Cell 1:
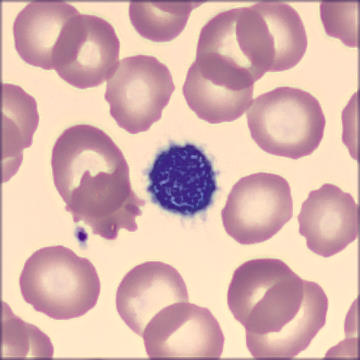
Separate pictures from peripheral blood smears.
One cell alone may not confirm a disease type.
Giant platelet.
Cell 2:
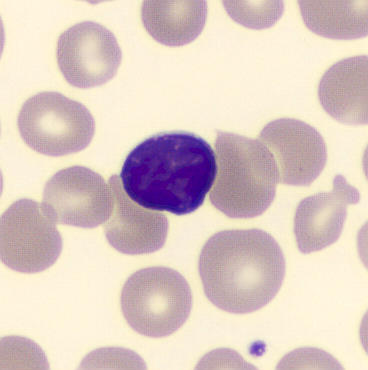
Chronic lymphocytic leukemia cell.
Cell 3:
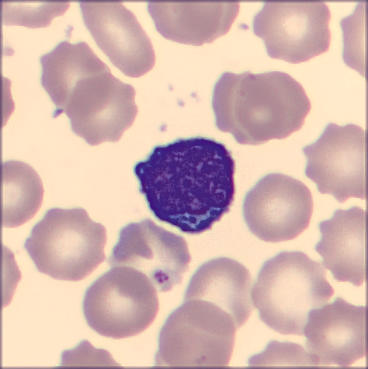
Lymphocyte.
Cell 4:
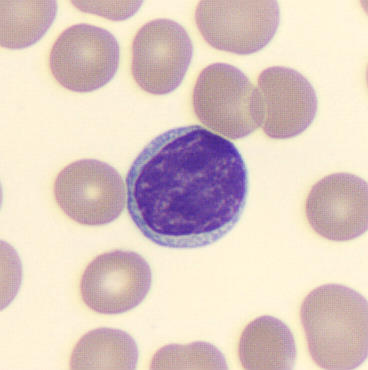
Chronic lymphocytic leukemia cell.